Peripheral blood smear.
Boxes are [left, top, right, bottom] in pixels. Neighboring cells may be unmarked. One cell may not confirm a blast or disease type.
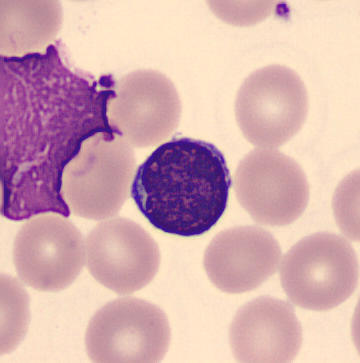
[131, 134, 232, 236]: chronic lymphocytic leukemia cell